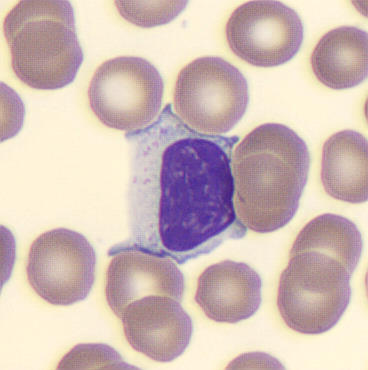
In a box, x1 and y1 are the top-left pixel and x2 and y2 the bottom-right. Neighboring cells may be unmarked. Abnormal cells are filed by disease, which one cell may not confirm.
Peripheral blood smear.
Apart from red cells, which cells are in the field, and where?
Large granular lymphocyte: x1=121 y1=104 x2=241 y2=267